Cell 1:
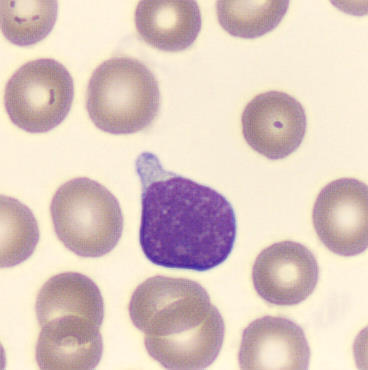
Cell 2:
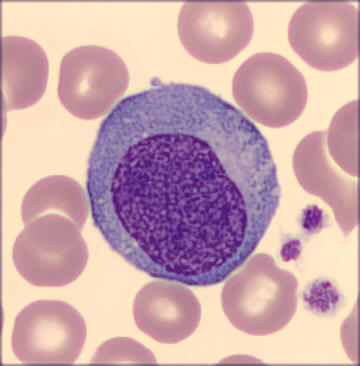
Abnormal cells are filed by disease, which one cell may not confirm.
Cells from blood smears; they may come from different patients.
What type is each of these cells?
Cell 1: lymphoblast
Cell 2: hyperbasophilic/activated lymphocyte